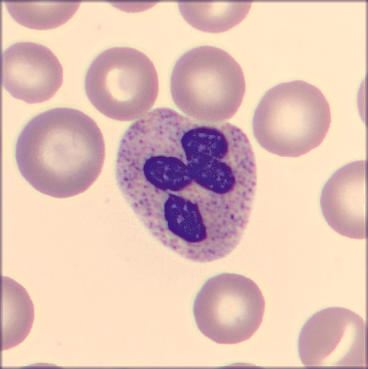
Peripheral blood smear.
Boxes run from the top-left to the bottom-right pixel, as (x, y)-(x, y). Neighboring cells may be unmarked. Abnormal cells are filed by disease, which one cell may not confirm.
(114, 106)-(258, 264): neutrophil